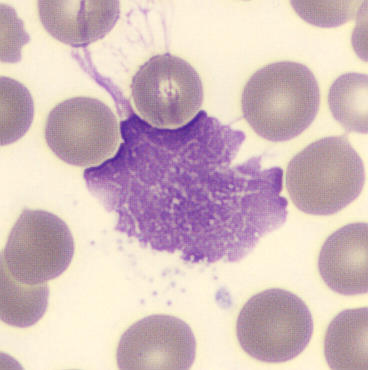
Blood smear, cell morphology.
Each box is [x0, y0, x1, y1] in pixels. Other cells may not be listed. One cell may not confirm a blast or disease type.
[84, 107, 289, 268]: lysed cell